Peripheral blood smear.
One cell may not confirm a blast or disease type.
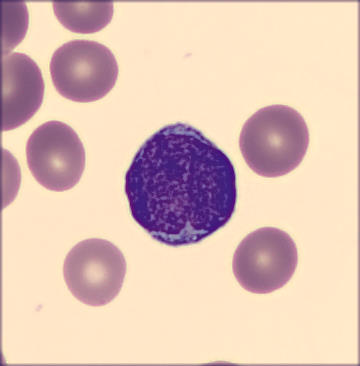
Cell type: follicular lymphoma cell.